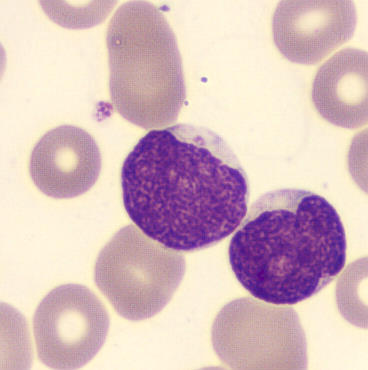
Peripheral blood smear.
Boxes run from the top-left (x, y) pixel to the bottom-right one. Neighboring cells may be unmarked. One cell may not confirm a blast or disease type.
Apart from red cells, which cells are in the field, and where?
Myeloblast: (118, 121) to (250, 253)
Myeloblast: (228, 186) to (349, 307)